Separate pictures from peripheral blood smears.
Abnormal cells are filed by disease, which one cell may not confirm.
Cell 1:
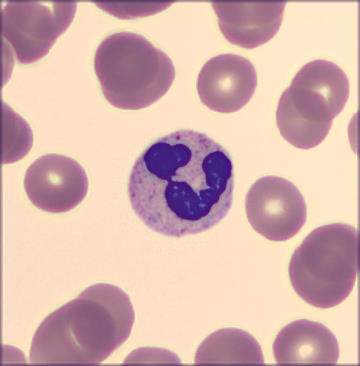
Neutrophil.
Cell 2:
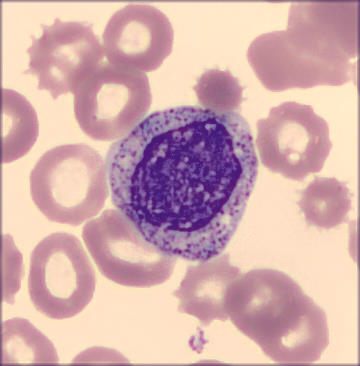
Myelocyte.